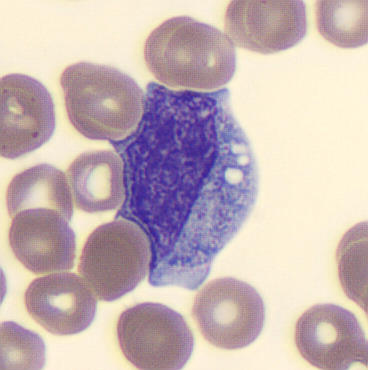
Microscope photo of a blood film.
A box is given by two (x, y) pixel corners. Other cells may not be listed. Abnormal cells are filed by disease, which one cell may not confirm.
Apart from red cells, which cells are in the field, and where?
Myelocyte: (112, 75)-(264, 291)